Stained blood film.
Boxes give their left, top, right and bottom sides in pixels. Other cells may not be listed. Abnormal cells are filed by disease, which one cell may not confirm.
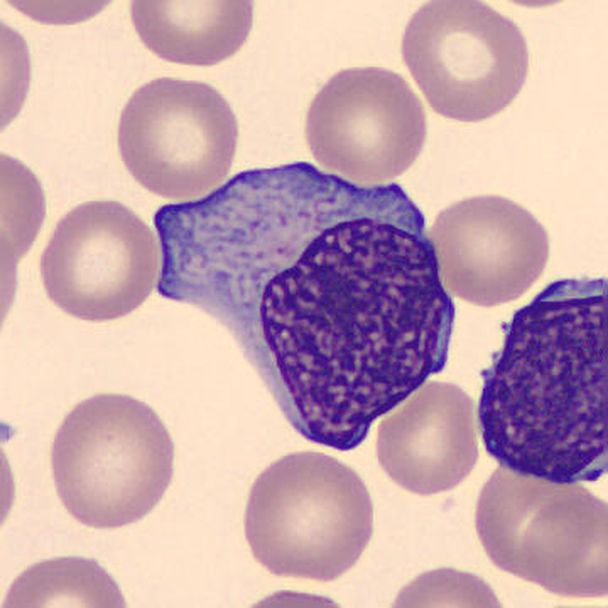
left=151, top=159, right=448, bottom=454: marginal zone lymphoma cell
left=476, top=272, right=606, bottom=485: marginal zone lymphoma cell